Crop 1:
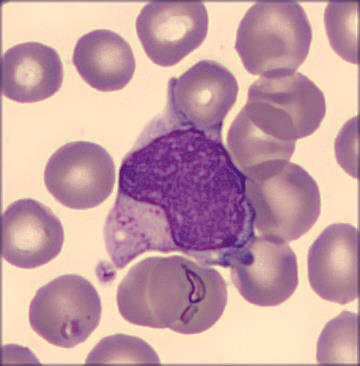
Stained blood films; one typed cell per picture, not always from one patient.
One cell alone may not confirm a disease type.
Hyperbasophilic/activated lymphocyte.
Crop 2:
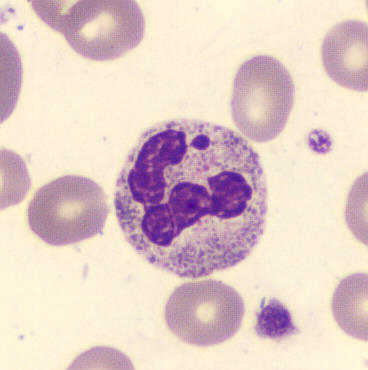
Neutrophil.